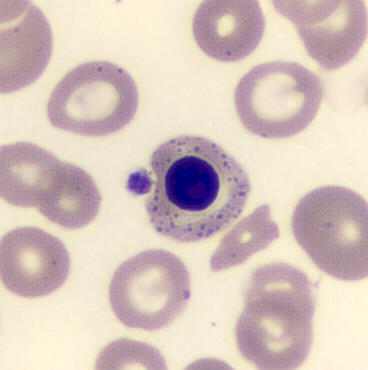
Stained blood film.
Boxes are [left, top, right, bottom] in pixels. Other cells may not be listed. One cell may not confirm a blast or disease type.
Erythroblast: [145, 133, 248, 243]